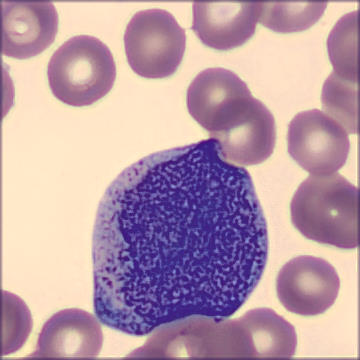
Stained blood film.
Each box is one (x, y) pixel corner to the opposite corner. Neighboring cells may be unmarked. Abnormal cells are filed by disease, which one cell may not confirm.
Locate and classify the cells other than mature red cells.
Acute promyelocytic leukemia (AML-M3) cell: (90, 137) to (266, 334)